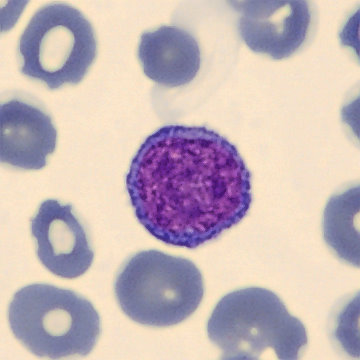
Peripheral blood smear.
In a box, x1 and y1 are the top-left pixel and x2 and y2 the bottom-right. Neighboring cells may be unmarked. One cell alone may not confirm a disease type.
Chronic lymphocytic leukemia cell: x1=122 y1=120 x2=255 y2=252